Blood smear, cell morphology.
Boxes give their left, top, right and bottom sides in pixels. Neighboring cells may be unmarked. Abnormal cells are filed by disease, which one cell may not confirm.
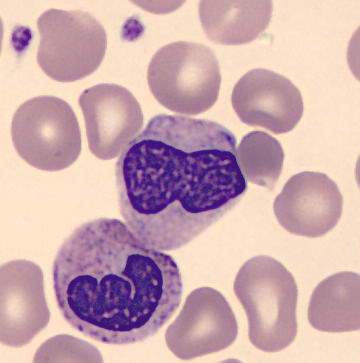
Metamyelocyte: left=113, top=114, right=248, bottom=252